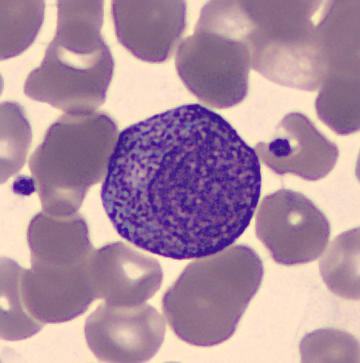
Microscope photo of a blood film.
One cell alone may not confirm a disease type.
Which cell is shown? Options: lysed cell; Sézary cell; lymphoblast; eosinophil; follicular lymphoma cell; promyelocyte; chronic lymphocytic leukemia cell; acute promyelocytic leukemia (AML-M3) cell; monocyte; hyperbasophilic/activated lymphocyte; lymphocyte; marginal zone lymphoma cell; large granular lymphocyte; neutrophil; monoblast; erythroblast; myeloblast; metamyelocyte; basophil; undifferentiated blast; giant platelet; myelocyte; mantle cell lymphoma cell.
Promyelocyte.